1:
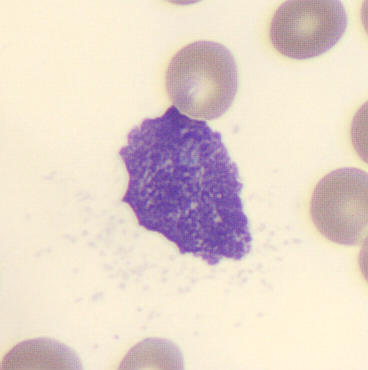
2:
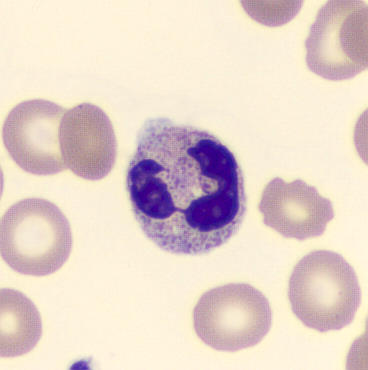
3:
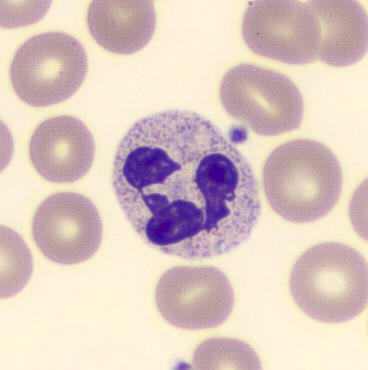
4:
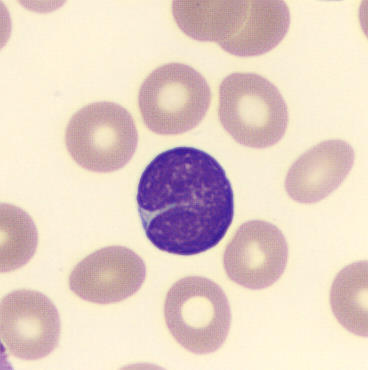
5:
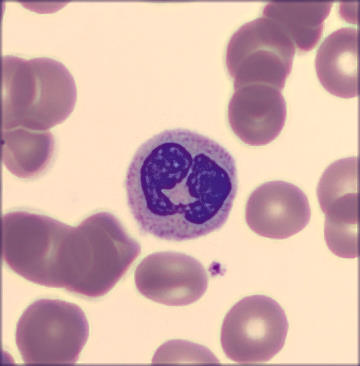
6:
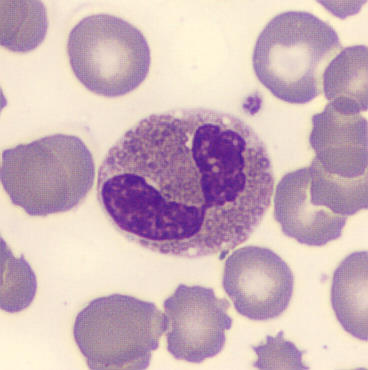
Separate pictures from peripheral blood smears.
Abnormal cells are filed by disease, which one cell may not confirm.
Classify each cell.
1: lysed cell
2: neutrophil
3: neutrophil
4: mantle cell lymphoma cell
5: neutrophil
6: eosinophil